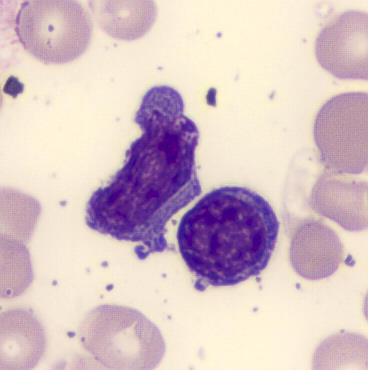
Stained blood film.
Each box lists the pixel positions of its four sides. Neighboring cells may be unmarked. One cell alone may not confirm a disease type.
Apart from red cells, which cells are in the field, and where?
Lymphoblast: left=83, top=83, right=204, bottom=258
Lymphoblast: left=178, top=180, right=279, bottom=289